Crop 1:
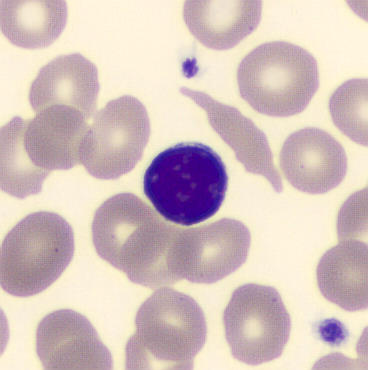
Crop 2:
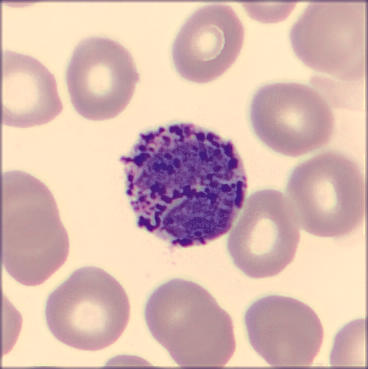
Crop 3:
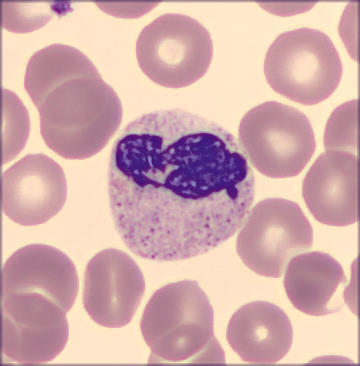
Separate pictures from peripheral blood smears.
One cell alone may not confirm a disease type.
Crop 1: chronic lymphocytic leukemia cell
Crop 2: basophil
Crop 3: neutrophil